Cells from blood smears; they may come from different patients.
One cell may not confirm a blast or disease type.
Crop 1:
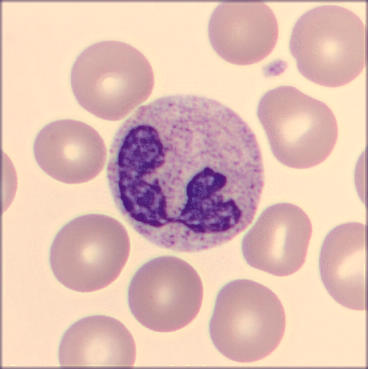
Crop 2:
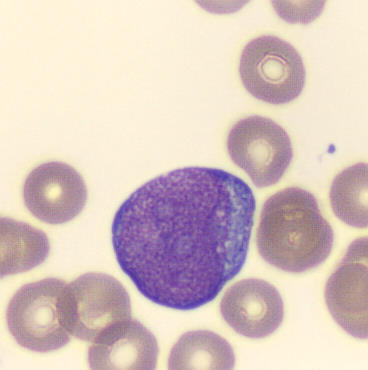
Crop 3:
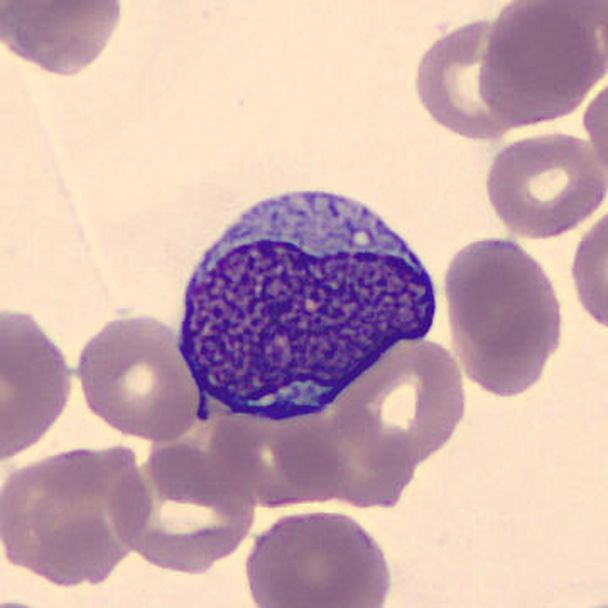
Crop 1: neutrophil
Crop 2: undifferentiated blast
Crop 3: myeloblast